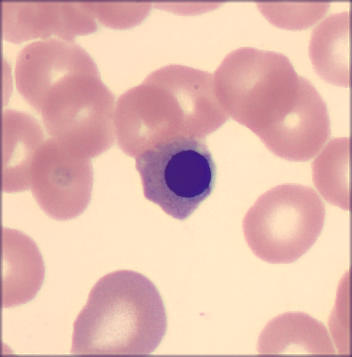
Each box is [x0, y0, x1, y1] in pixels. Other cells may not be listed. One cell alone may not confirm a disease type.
Microscope photo of a blood film.
[136, 132, 216, 218]: erythroblast